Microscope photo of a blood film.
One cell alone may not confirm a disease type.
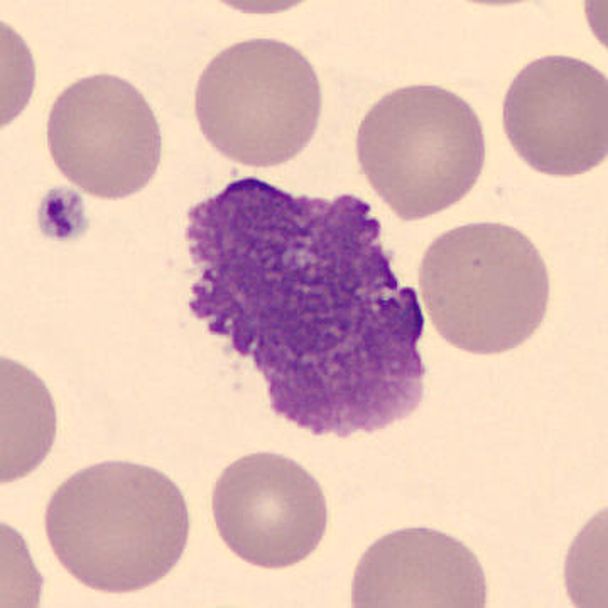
This is a lysed cell.